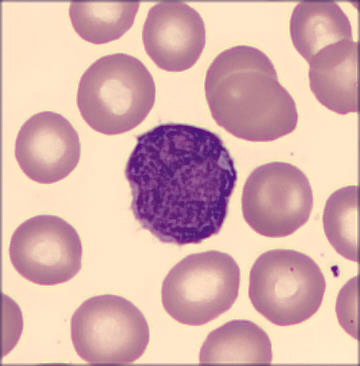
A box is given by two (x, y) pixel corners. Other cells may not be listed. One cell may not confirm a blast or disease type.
Microscope photo of a blood film.
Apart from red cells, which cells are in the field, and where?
Mantle cell lymphoma cell: (124, 121)-(238, 246)